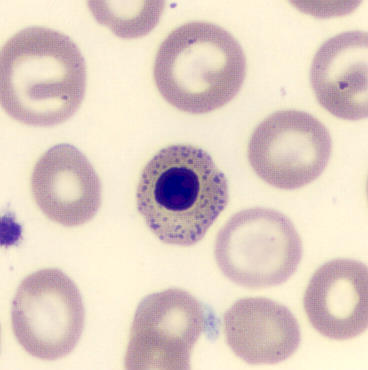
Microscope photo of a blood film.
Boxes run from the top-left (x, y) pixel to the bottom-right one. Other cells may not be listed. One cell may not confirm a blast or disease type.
Erythroblast: (133, 141) to (229, 246)